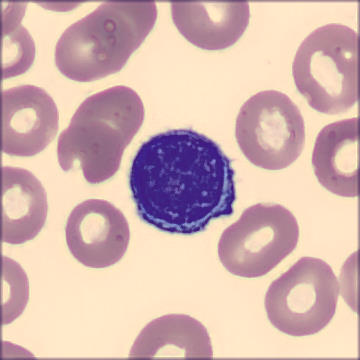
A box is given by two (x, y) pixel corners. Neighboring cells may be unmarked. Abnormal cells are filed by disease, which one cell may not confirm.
Blood smear, cell morphology.
Lymphocyte: (126, 125)-(238, 236)